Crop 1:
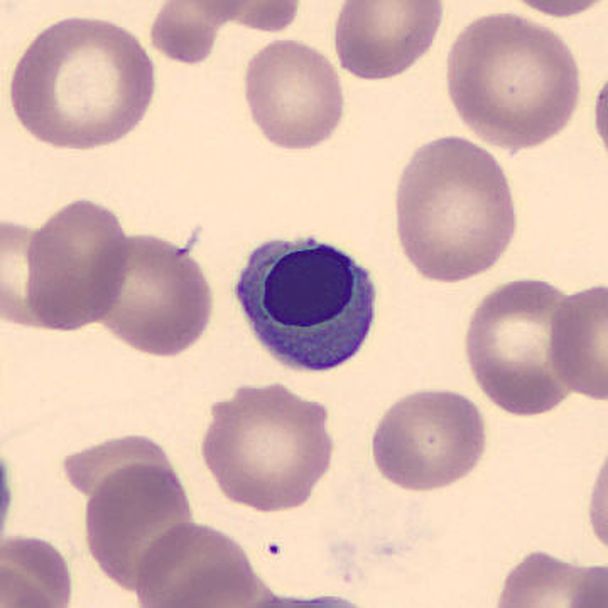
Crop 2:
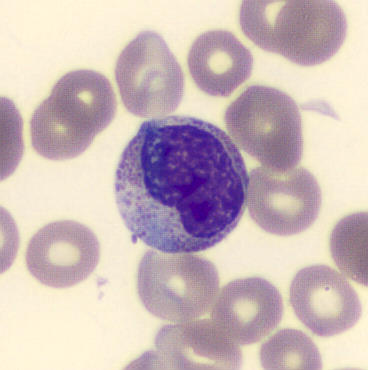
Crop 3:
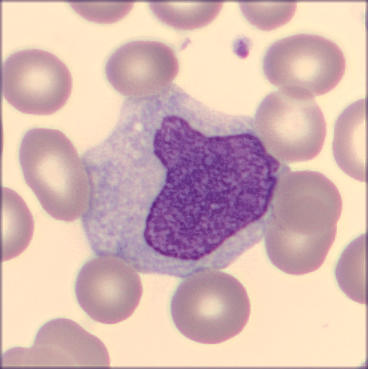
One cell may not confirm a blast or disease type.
Stained blood films; one typed cell per picture, not always from one patient.
Crop 1: erythroblast
Crop 2: metamyelocyte
Crop 3: monocyte